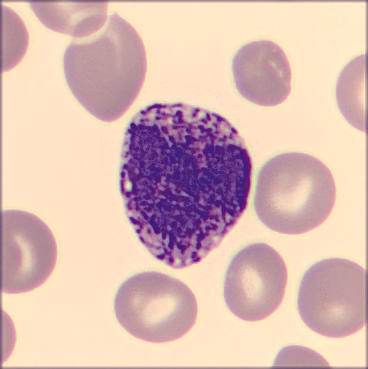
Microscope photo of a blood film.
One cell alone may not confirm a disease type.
Basophil.